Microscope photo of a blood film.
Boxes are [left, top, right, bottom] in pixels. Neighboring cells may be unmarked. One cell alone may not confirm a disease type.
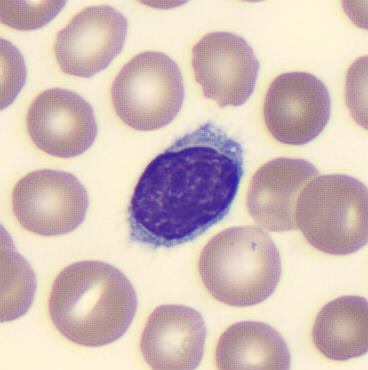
[125, 120, 248, 250]: chronic lymphocytic leukemia cell